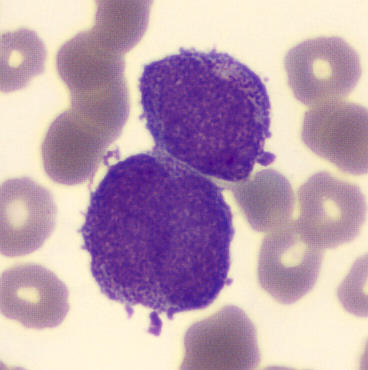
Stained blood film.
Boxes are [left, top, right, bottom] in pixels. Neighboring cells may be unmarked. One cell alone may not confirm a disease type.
Acute promyelocytic leukemia (AML-M3) cell: [78, 152, 236, 319]
Acute promyelocytic leukemia (AML-M3) cell: [137, 44, 275, 183]